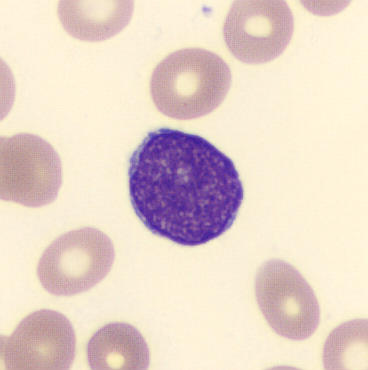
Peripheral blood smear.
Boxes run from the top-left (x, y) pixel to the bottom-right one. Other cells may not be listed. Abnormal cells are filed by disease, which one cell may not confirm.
Mantle cell lymphoma cell: (126, 125) to (245, 249)